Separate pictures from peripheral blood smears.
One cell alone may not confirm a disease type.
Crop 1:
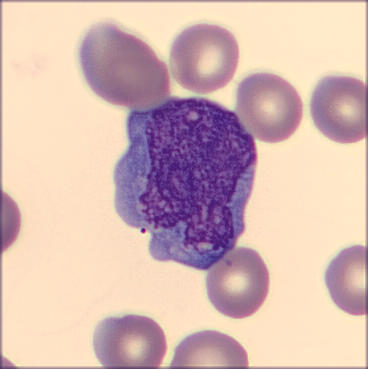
Lymphoblast.
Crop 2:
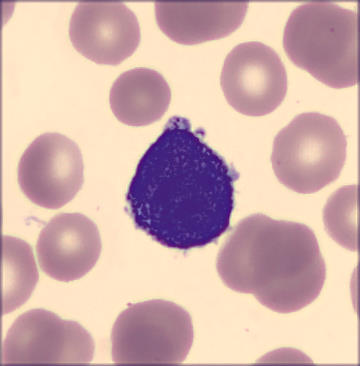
Acute promyelocytic leukemia (AML-M3) cell.
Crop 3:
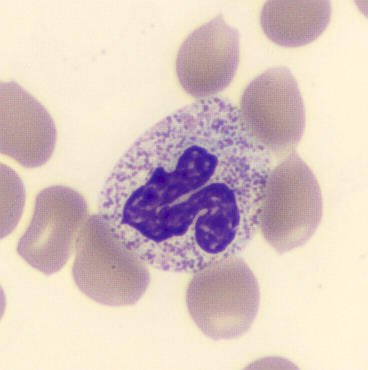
Neutrophil.
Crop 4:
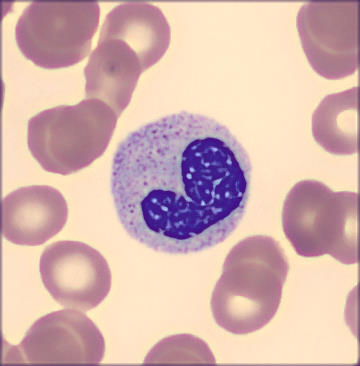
Neutrophil.